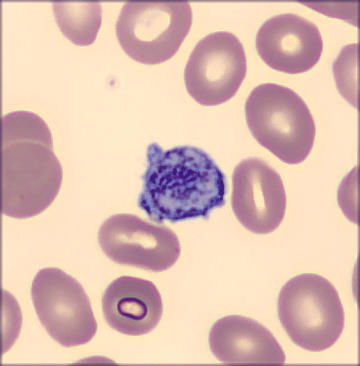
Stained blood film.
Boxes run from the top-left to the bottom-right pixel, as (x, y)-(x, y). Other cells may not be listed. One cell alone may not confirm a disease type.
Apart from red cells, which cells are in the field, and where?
Giant platelet: (136, 140)-(227, 224)